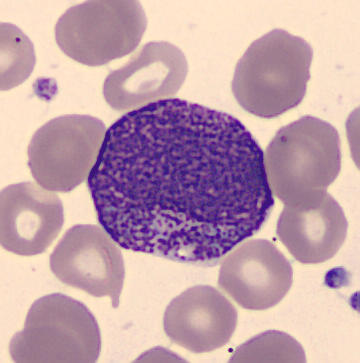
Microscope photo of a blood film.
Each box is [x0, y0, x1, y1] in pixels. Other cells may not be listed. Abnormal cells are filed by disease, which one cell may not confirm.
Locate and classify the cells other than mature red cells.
Promyelocyte: [86, 96, 269, 266]